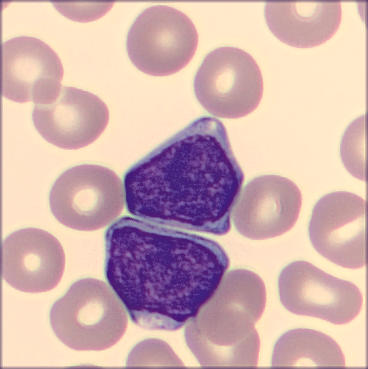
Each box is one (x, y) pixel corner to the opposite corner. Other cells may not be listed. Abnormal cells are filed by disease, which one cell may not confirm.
Microscope photo of a blood film.
Chronic lymphocytic leukemia cell: (103, 212) to (229, 330)
Chronic lymphocytic leukemia cell: (123, 115) to (244, 239)